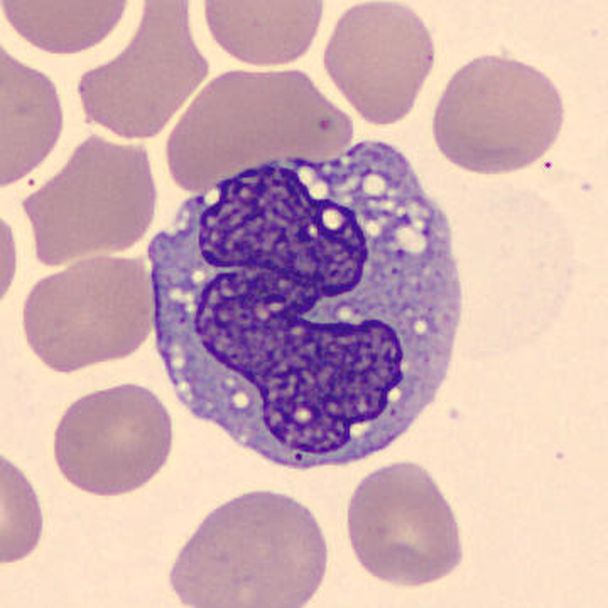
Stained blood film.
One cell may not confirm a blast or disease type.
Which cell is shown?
Monocyte.